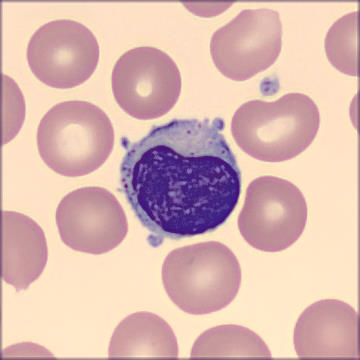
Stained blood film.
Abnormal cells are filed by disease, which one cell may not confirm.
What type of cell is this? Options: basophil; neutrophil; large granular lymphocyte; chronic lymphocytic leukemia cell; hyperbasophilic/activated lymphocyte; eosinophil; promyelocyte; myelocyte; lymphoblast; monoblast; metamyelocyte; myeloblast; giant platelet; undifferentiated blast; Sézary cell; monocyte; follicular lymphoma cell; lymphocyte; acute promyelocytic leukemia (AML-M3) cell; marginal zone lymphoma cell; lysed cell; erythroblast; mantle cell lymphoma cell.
Large granular lymphocyte.